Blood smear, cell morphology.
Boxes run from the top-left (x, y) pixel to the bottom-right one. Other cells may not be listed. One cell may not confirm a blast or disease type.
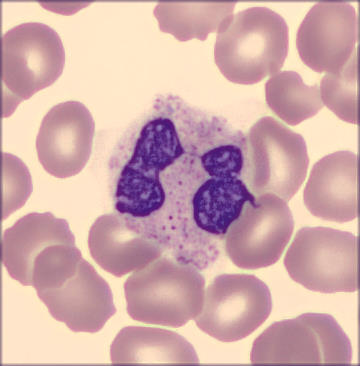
Neutrophil: (106, 92) to (250, 270)